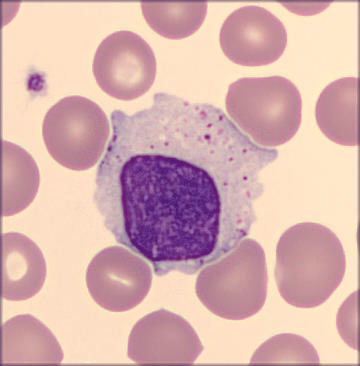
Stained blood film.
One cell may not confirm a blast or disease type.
This is a large granular lymphocyte.